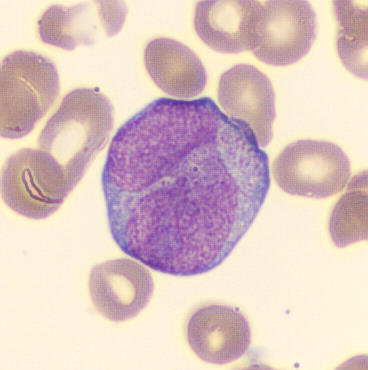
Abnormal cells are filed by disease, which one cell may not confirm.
Blood smear, cell morphology.
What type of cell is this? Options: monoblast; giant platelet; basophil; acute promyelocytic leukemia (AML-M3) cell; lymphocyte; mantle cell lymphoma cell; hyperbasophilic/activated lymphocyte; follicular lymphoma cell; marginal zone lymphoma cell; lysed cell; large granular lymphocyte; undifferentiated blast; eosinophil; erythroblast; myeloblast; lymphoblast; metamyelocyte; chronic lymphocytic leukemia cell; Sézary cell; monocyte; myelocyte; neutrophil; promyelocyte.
The cell is an acute promyelocytic leukemia (AML-M3) cell.